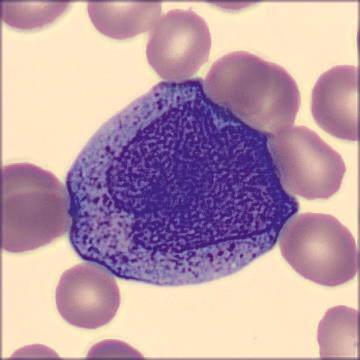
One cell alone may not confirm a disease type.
Microscope photo of a blood film.
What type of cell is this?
Acute promyelocytic leukemia (AML-M3) cell.